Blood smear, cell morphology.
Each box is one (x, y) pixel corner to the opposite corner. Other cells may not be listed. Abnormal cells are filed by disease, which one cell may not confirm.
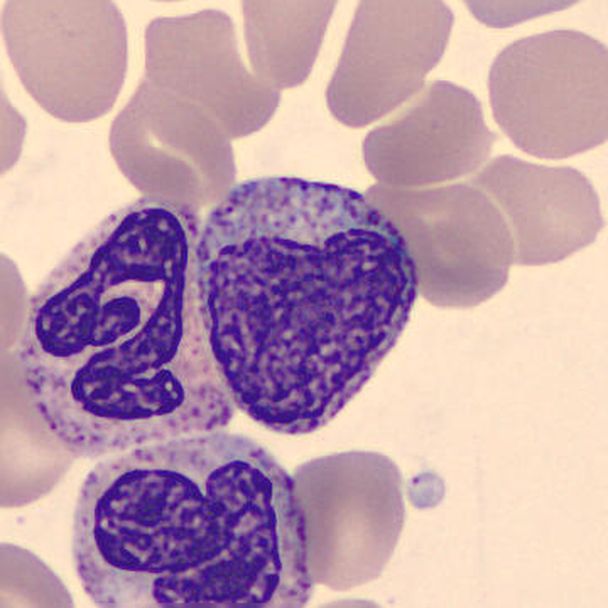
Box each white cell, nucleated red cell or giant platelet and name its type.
3 cells are marked: neutrophil (2) and myelocyte (1).
Neutrophil: (20, 172) to (228, 448)
Neutrophil: (48, 436) to (328, 592)
Myelocyte: (193, 174) to (424, 435)